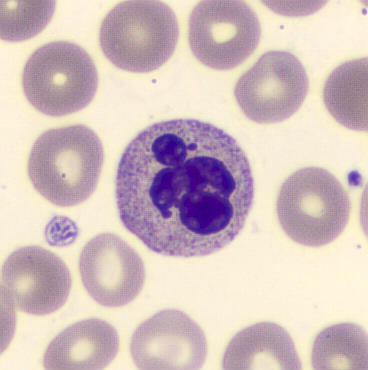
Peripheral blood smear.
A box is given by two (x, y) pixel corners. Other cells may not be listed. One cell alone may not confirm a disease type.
Neutrophil: (111, 116)-(258, 262)